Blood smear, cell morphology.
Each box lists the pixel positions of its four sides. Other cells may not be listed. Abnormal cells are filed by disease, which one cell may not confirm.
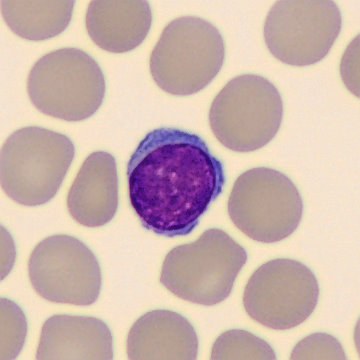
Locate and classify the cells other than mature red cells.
Chronic lymphocytic leukemia cell: left=125, top=122, right=226, bottom=240